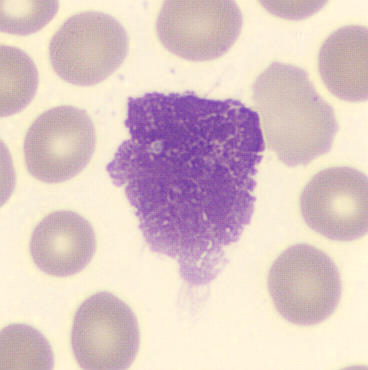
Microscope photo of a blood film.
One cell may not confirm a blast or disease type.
Cell type: lysed cell.